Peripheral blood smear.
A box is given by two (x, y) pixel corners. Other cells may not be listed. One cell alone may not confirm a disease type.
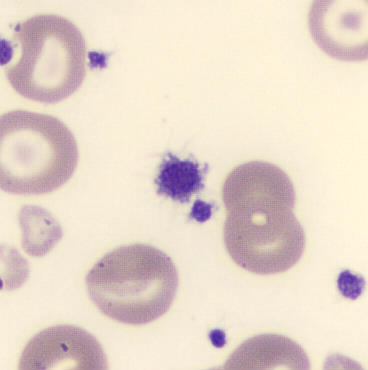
Giant platelet: (149, 135)-(207, 205)